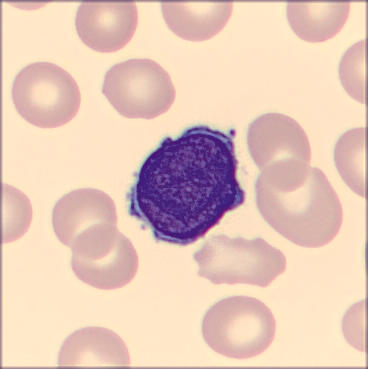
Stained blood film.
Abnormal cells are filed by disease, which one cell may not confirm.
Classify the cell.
This is a Sézary cell.